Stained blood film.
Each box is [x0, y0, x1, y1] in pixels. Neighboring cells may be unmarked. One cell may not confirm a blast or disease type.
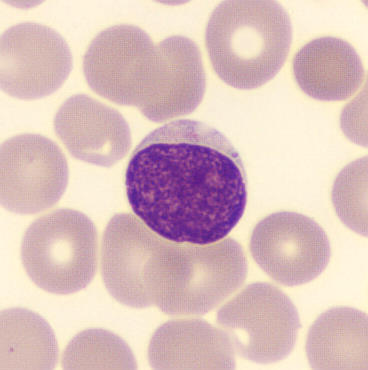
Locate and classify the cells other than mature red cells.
Myeloblast: [124, 118, 250, 245]